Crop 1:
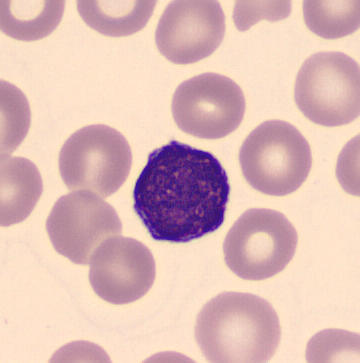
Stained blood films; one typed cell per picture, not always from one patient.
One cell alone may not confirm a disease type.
Chronic lymphocytic leukemia cell.
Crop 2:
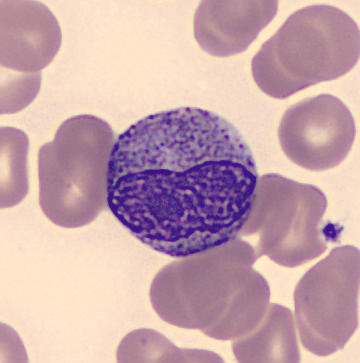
Metamyelocyte.
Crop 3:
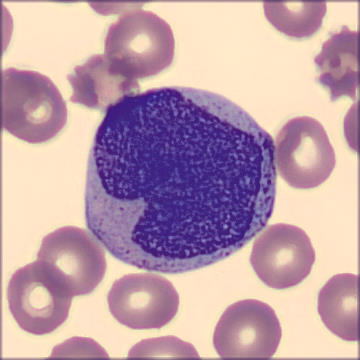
Acute promyelocytic leukemia (AML-M3) cell.
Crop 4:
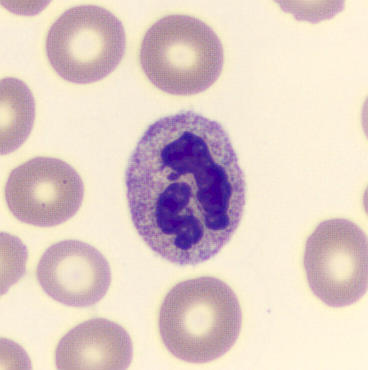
Neutrophil.